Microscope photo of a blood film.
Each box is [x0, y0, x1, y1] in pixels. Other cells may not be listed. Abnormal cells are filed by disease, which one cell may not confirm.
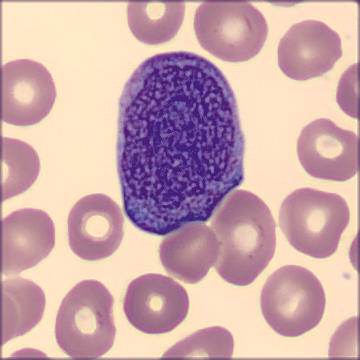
[113, 48, 247, 236]: acute promyelocytic leukemia (AML-M3) cell